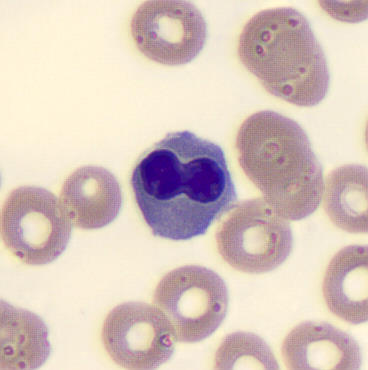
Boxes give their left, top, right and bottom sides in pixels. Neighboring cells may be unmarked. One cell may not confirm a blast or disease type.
Peripheral blood smear.
Erythroblast: left=129, top=126, right=237, bottom=243